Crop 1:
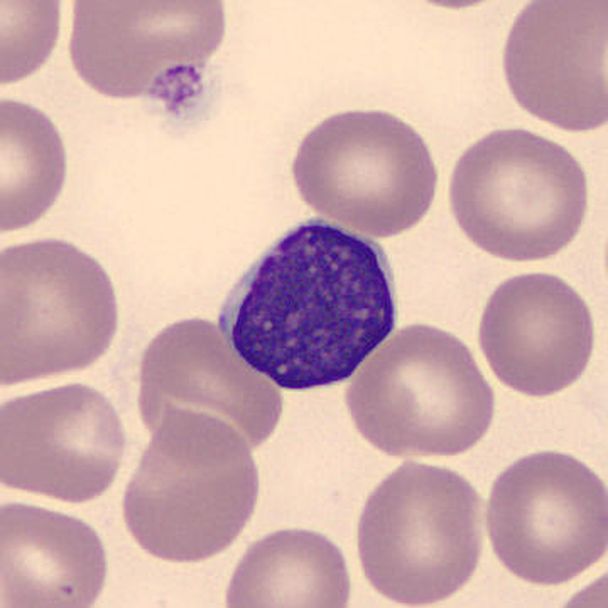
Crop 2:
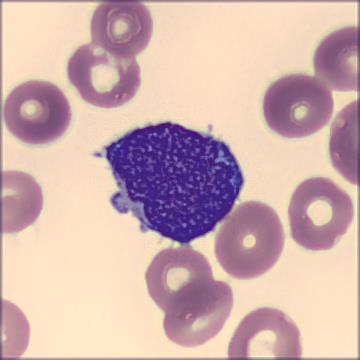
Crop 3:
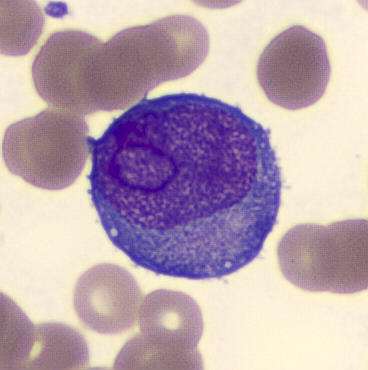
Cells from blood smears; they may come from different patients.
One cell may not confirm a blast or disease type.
Crop 1: chronic lymphocytic leukemia cell
Crop 2: undifferentiated blast
Crop 3: monoblast